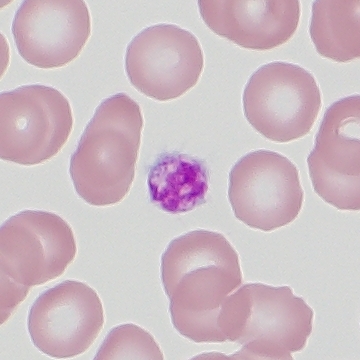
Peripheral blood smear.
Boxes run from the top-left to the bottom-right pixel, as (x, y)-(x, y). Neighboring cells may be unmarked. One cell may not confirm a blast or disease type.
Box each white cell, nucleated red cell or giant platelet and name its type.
Giant platelet: (141, 146)-(214, 216)